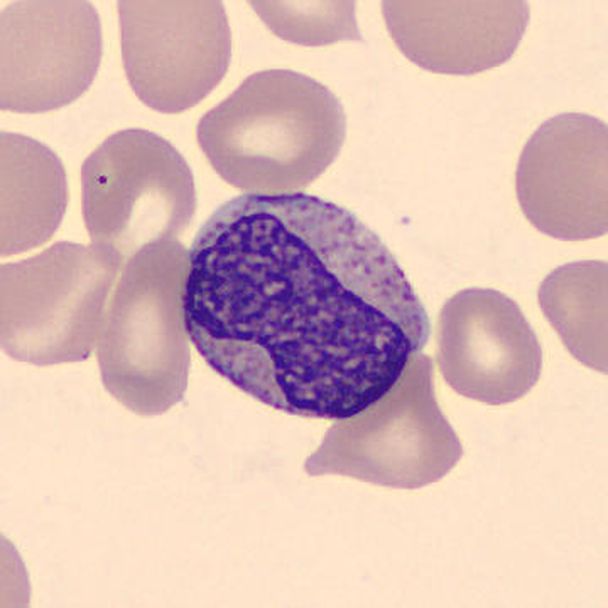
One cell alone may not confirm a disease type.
Stained blood film.
This is a metamyelocyte.